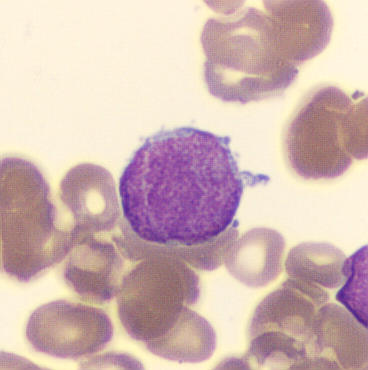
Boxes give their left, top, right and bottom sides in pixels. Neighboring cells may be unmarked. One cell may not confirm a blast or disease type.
Microscope photo of a blood film.
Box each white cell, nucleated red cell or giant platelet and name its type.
Acute promyelocytic leukemia (AML-M3) cell: left=115, top=122, right=244, bottom=269